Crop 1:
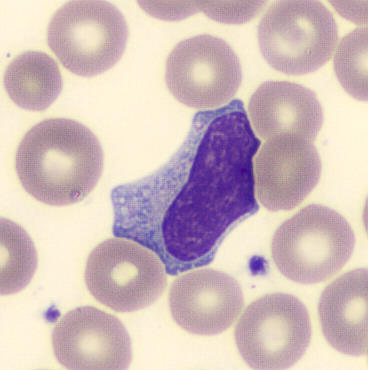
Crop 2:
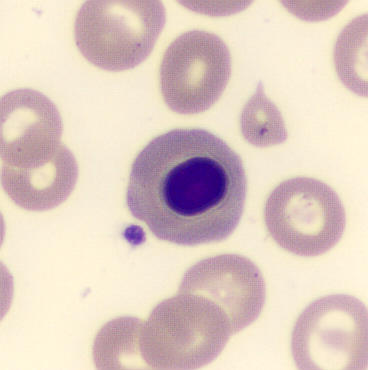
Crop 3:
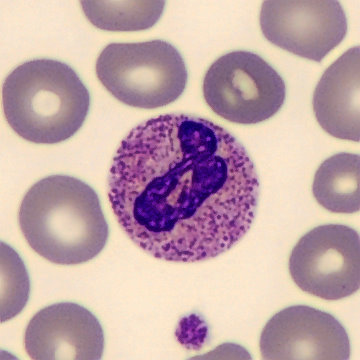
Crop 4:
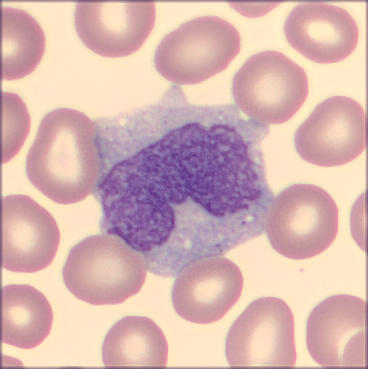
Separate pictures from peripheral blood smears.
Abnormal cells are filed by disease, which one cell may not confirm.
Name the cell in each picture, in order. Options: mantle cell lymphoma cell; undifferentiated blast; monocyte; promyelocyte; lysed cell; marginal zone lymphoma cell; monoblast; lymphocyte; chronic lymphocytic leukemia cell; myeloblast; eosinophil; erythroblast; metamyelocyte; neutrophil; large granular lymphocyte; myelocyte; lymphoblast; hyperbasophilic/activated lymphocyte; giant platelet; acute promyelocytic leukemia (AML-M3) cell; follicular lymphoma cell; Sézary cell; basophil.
Crop 1: hyperbasophilic/activated lymphocyte
Crop 2: erythroblast
Crop 3: neutrophil
Crop 4: monocyte